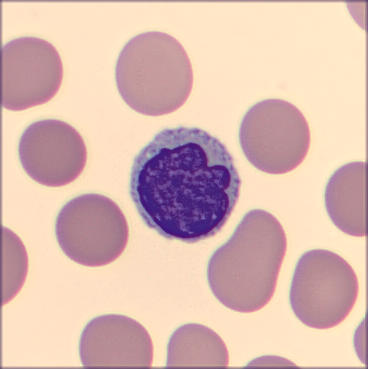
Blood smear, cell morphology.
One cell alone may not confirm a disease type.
The cell is a lymphocyte.